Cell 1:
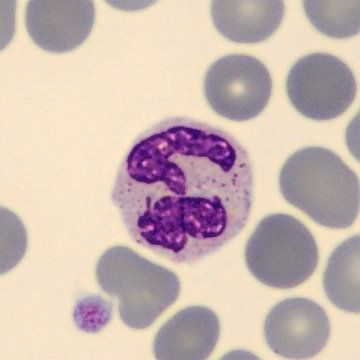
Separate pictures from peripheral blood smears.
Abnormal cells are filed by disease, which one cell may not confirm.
Neutrophil.
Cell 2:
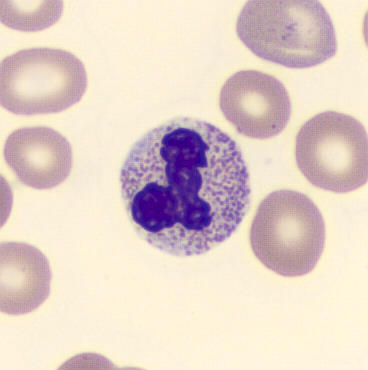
Neutrophil.